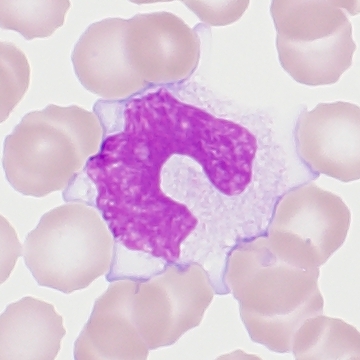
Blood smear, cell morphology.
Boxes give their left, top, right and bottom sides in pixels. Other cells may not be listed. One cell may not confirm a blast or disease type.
left=84, top=70, right=287, bottom=281: monocyte